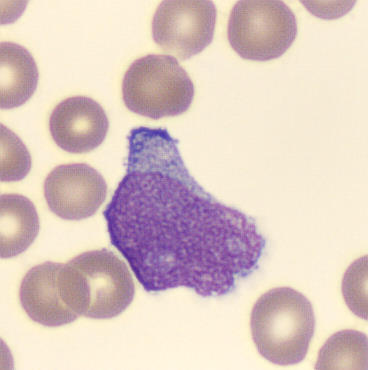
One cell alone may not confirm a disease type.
Blood smear, cell morphology.
Cell type: undifferentiated blast.